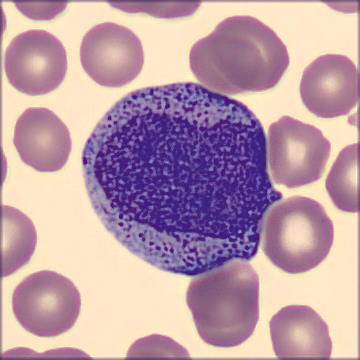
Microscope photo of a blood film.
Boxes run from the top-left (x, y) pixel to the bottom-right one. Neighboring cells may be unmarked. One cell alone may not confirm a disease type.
(80, 78) to (273, 278): acute promyelocytic leukemia (AML-M3) cell